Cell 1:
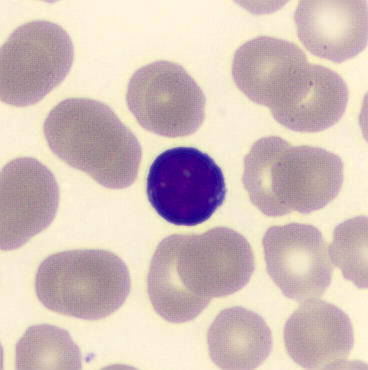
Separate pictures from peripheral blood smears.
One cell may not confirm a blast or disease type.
Chronic lymphocytic leukemia cell.
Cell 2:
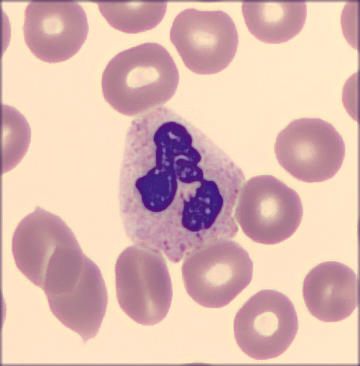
Neutrophil.
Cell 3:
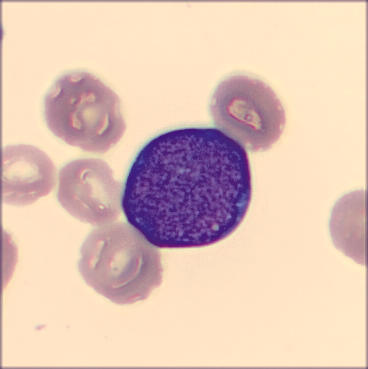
Lymphoblast.
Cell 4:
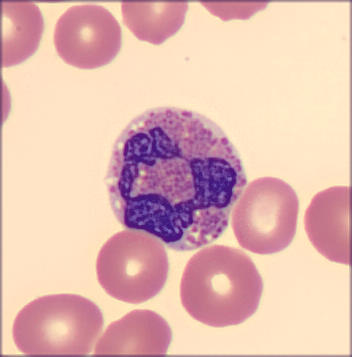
Eosinophil.